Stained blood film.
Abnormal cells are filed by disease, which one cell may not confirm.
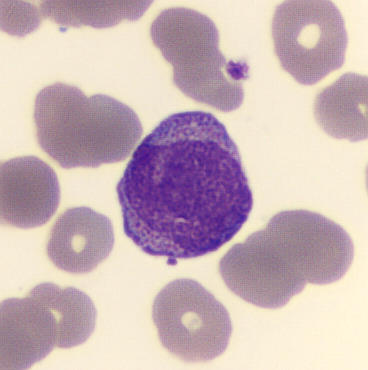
Classified as an acute promyelocytic leukemia (AML-M3) cell.